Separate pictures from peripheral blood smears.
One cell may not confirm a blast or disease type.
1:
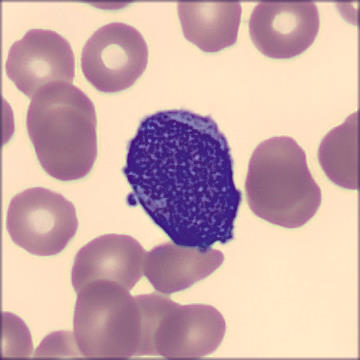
Acute promyelocytic leukemia (AML-M3) cell.
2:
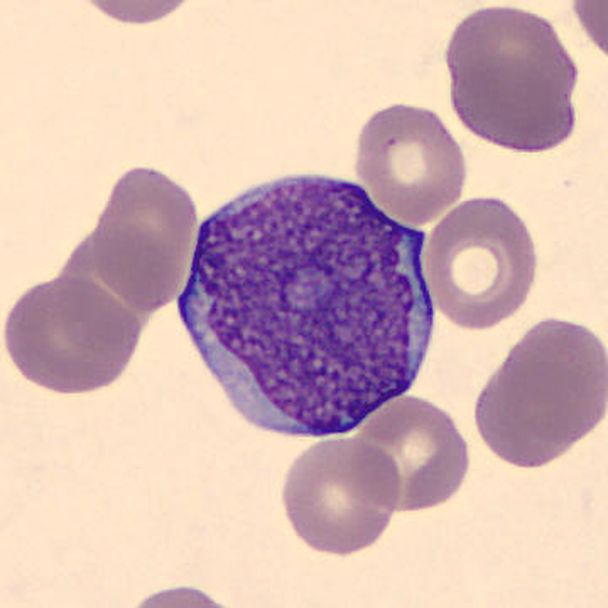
Myeloblast.
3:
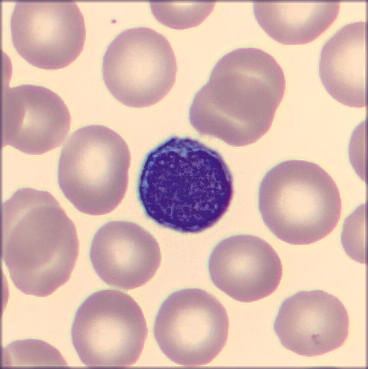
Lymphocyte.
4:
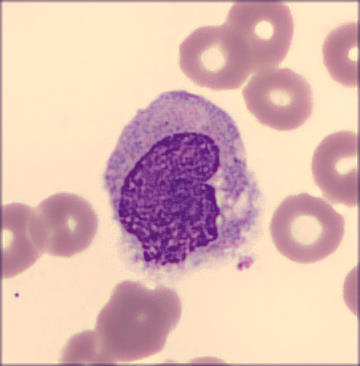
Monocyte.